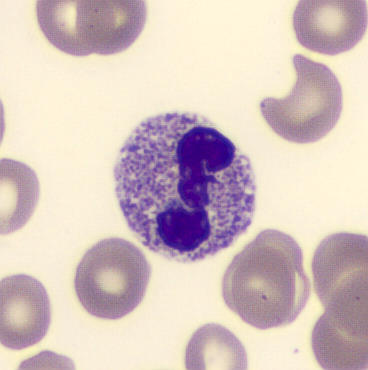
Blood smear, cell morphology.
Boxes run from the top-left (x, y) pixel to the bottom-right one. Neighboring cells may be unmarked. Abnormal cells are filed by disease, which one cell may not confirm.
Neutrophil: (111, 108) to (259, 265)